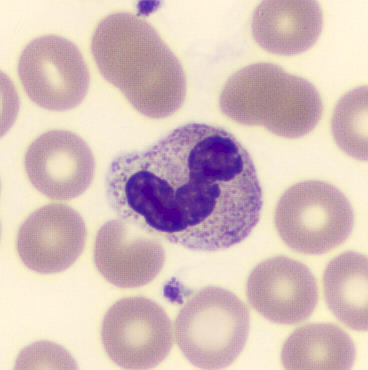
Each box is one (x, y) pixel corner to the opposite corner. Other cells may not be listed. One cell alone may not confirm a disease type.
Microscope photo of a blood film.
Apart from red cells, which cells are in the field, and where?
Neutrophil: (105, 119) to (265, 254)